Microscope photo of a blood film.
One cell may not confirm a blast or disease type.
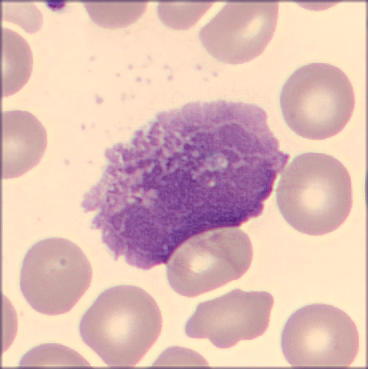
The cell is a lysed cell.